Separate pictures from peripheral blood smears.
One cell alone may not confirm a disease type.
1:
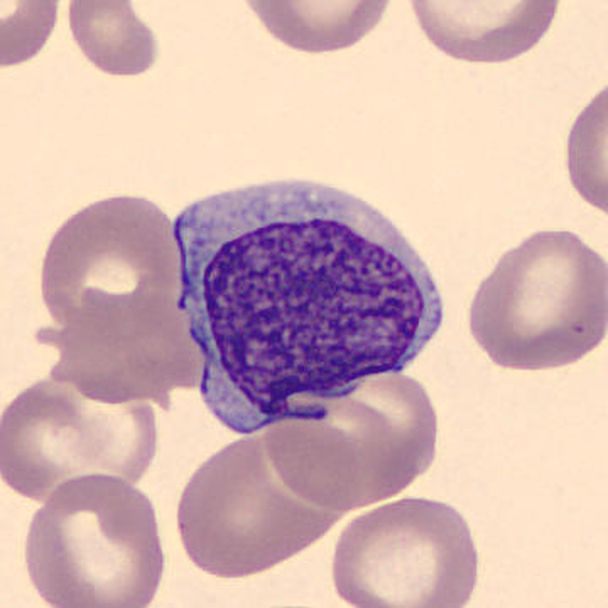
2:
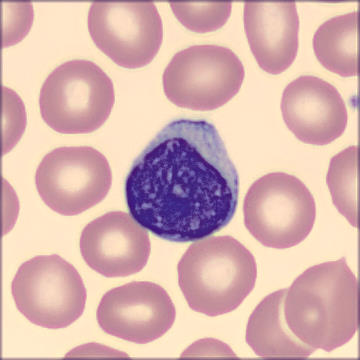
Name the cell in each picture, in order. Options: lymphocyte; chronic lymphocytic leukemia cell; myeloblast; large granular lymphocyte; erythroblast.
1: myeloblast
2: chronic lymphocytic leukemia cell